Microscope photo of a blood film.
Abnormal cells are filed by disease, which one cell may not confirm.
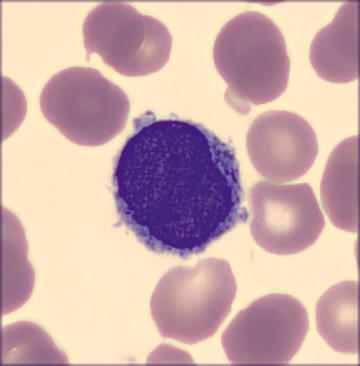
This is an acute promyelocytic leukemia (AML-M3) cell.